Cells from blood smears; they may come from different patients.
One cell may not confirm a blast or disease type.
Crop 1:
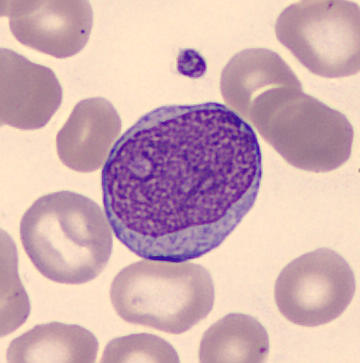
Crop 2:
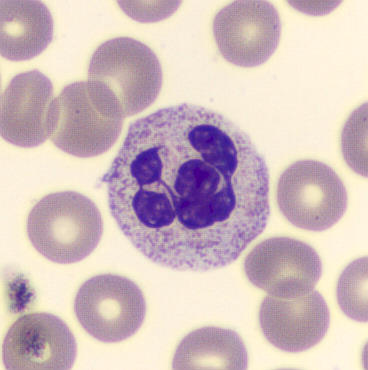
Crop 1: mantle cell lymphoma cell
Crop 2: neutrophil